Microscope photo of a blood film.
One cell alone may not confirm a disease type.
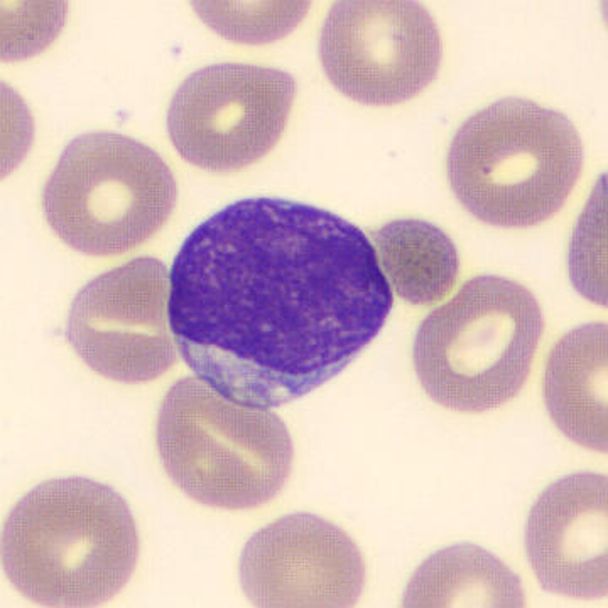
Classified as an undifferentiated blast.